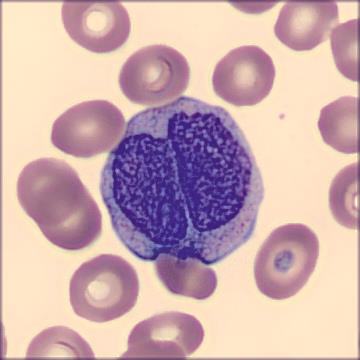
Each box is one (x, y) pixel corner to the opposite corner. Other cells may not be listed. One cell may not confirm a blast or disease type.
Stained blood film.
Acute promyelocytic leukemia (AML-M3) cell: (99, 95) to (263, 290)